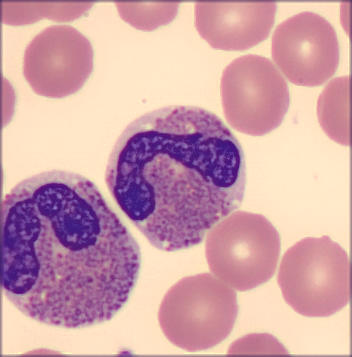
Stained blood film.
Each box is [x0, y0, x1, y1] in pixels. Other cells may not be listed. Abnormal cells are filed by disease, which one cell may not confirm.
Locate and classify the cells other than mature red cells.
Eosinophil: [0, 169, 142, 330]
Eosinophil: [105, 102, 247, 250]